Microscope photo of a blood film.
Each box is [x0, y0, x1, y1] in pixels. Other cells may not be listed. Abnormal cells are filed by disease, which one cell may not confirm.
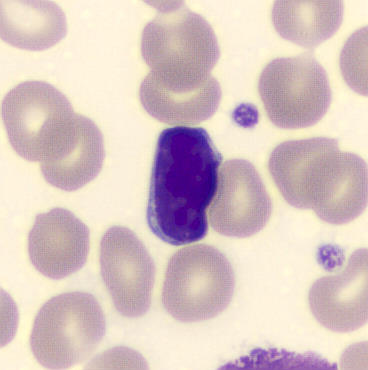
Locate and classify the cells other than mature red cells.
Chronic lymphocytic leukemia cell: [145, 123, 220, 245]